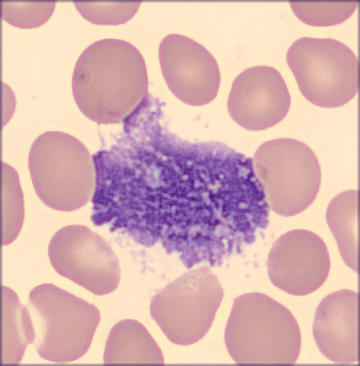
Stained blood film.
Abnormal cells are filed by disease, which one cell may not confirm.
Classified as a lysed cell.